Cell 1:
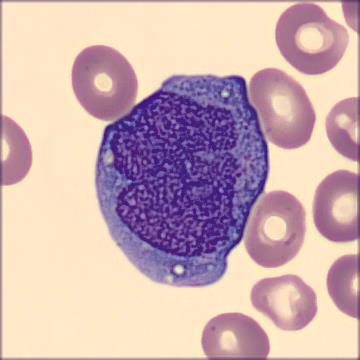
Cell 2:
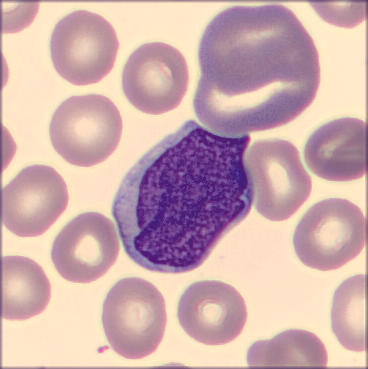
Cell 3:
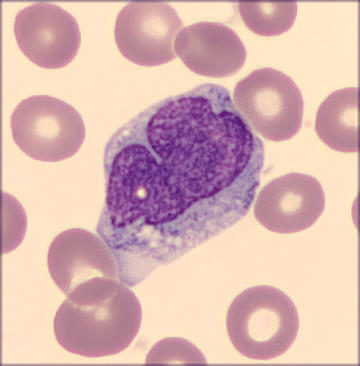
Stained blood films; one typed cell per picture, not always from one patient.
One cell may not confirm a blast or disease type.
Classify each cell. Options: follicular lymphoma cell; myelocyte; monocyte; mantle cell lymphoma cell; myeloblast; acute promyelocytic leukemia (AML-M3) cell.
Cell 1: acute promyelocytic leukemia (AML-M3) cell
Cell 2: myeloblast
Cell 3: monocyte